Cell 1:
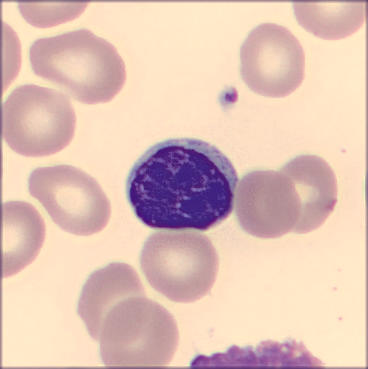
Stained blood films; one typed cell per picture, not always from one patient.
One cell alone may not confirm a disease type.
Chronic lymphocytic leukemia cell.
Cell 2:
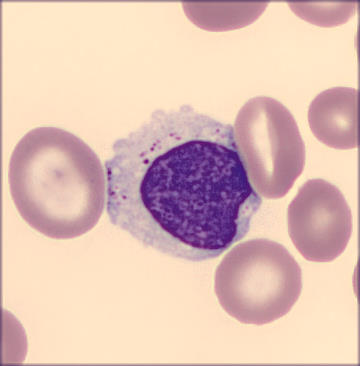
Large granular lymphocyte.
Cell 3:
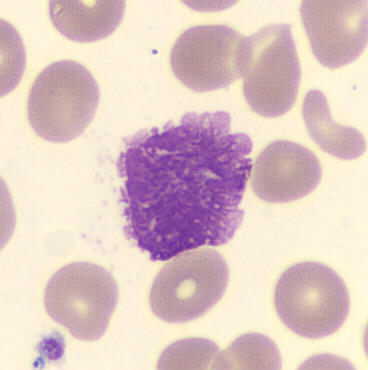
Lysed cell.
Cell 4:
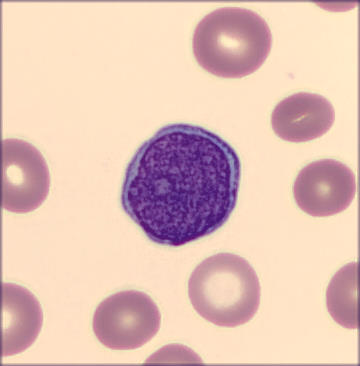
Lymphoblast.
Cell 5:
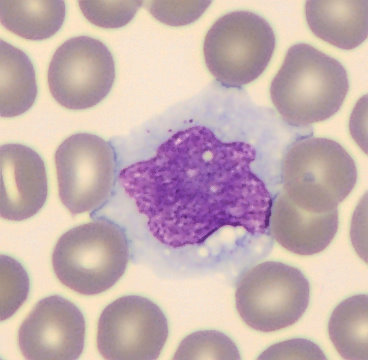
Monocyte.
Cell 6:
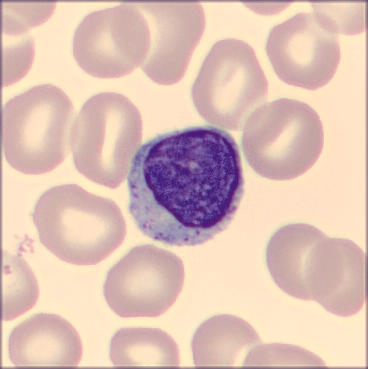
Large granular lymphocyte.
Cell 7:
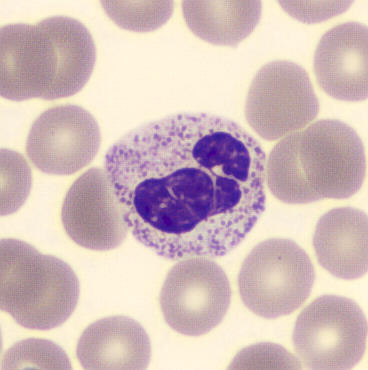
Neutrophil.
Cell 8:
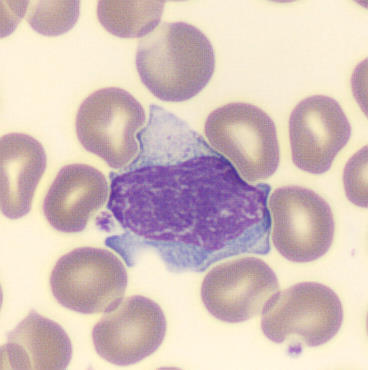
Hyperbasophilic/activated lymphocyte.